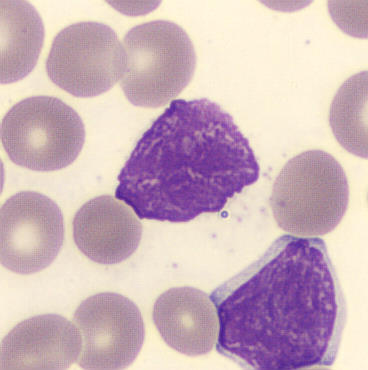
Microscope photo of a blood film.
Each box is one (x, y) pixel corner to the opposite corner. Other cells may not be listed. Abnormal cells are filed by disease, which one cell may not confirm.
Lysed cell: (115, 96) to (260, 224)